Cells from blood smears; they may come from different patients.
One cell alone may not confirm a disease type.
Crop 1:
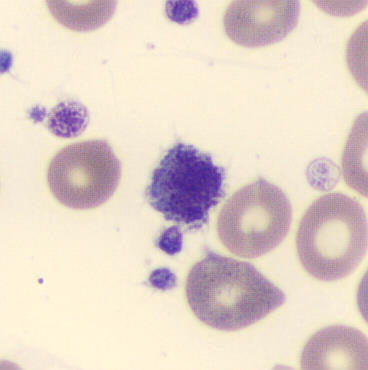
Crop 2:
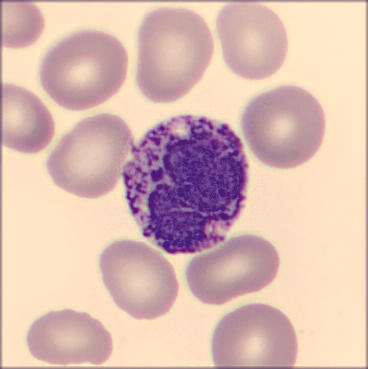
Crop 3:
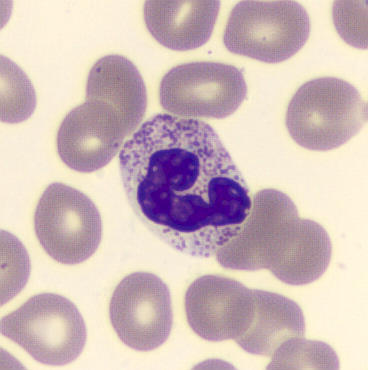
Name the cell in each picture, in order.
Crop 1: giant platelet
Crop 2: basophil
Crop 3: neutrophil